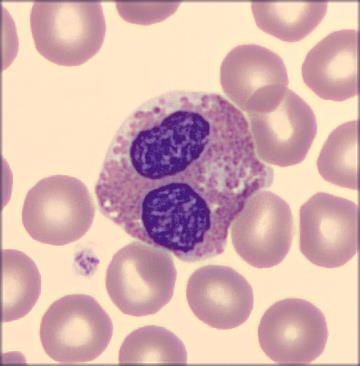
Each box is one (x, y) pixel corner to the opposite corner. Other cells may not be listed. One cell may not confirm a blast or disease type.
Peripheral blood smear.
Eosinophil: (93, 87) to (264, 263)